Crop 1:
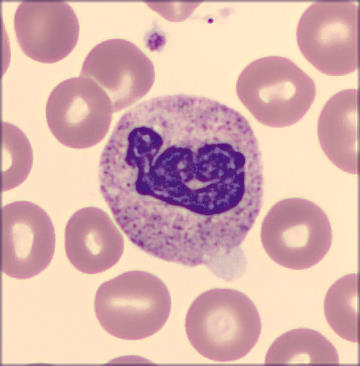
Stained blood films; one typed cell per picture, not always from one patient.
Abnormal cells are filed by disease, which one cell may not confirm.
Neutrophil.
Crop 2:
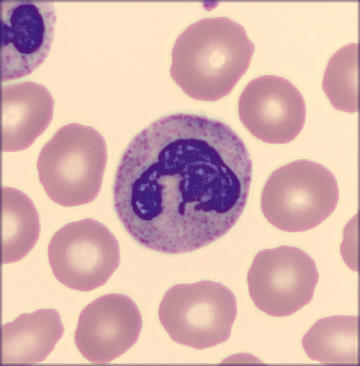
Neutrophil.